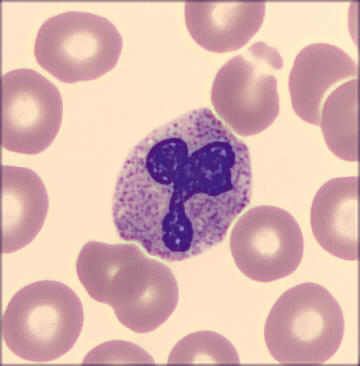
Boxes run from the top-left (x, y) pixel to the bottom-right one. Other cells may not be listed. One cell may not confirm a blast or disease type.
Stained blood film.
Neutrophil: (111, 107) to (253, 263)